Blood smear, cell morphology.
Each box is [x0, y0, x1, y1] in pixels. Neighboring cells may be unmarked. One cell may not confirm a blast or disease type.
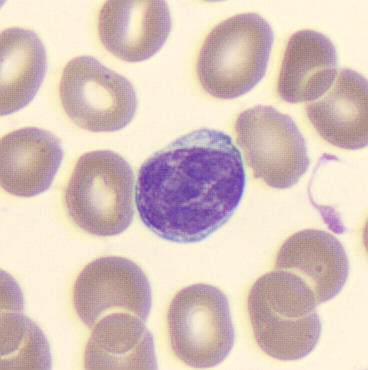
Chronic lymphocytic leukemia cell: [132, 122, 249, 246]